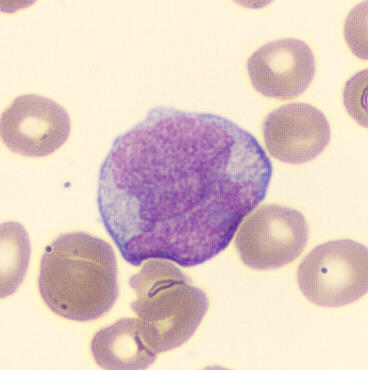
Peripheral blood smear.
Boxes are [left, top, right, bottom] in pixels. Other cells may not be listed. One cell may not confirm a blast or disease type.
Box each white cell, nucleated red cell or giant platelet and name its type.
Acute promyelocytic leukemia (AML-M3) cell: [93, 103, 272, 272]